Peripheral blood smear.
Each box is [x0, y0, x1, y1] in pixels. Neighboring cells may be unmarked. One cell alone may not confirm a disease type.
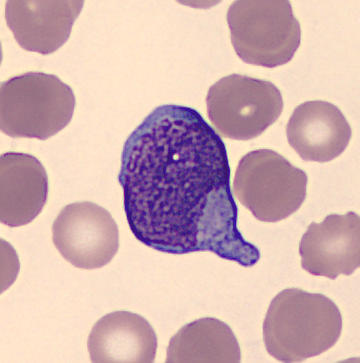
Myeloblast: [107, 90, 228, 250]